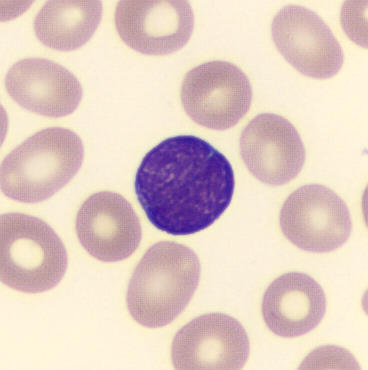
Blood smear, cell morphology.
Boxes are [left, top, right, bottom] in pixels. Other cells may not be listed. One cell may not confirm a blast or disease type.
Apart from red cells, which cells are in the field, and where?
Mantle cell lymphoma cell: [133, 132, 236, 237]